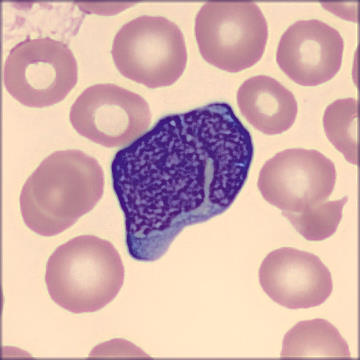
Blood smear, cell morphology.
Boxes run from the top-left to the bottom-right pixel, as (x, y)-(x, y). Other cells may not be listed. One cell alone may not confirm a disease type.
Undifferentiated blast: (109, 100)-(254, 263)